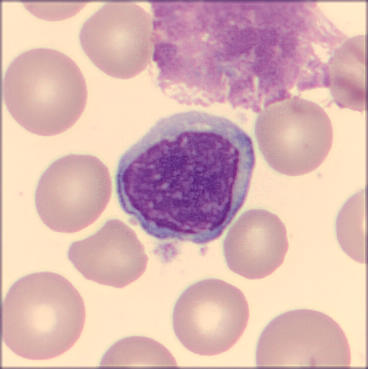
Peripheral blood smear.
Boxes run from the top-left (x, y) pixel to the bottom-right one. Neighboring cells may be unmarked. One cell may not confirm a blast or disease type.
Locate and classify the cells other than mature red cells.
Hyperbasophilic/activated lymphocyte: (113, 0) to (338, 108)
Hyperbasophilic/activated lymphocyte: (115, 109) to (257, 245)